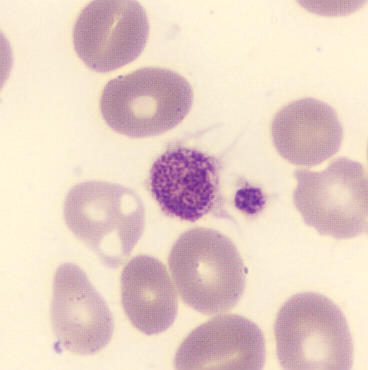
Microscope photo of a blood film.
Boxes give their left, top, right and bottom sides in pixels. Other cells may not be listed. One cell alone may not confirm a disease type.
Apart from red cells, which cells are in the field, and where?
Giant platelet: left=139, top=125, right=231, bottom=217